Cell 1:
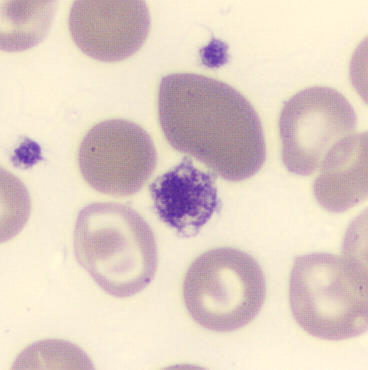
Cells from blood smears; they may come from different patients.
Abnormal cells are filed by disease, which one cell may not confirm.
Giant platelet.
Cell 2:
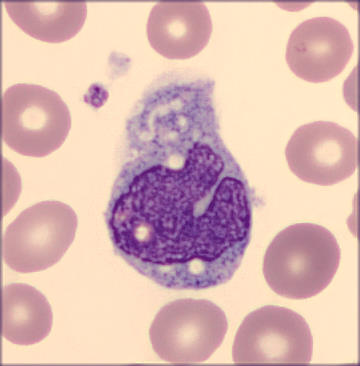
Monocyte.
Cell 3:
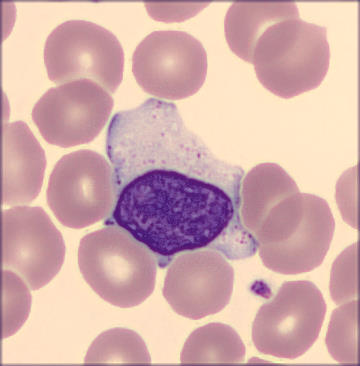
Large granular lymphocyte.
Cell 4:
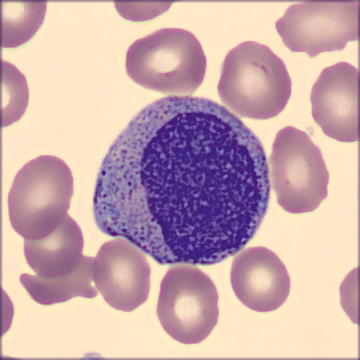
Acute promyelocytic leukemia (AML-M3) cell.
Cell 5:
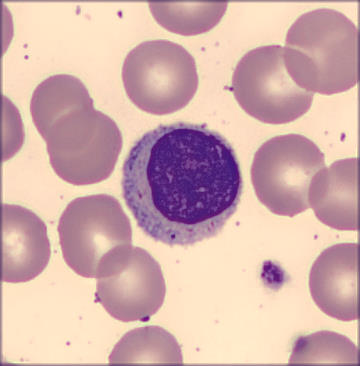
Large granular lymphocyte.
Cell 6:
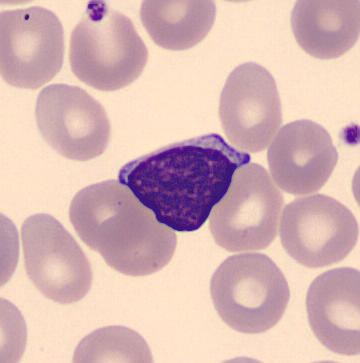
Chronic lymphocytic leukemia cell.
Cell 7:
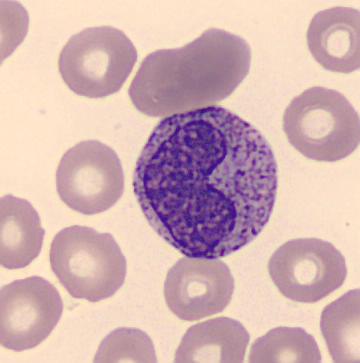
Metamyelocyte.
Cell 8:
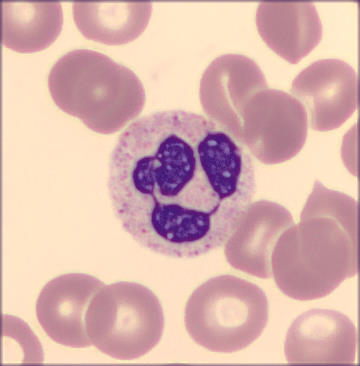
Neutrophil.